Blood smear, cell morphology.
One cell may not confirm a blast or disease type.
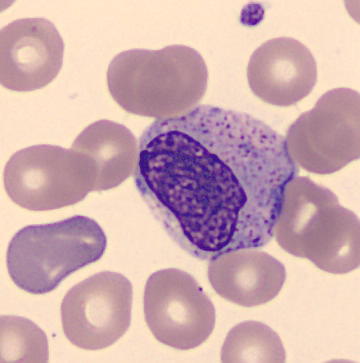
The cell is a myelocyte.